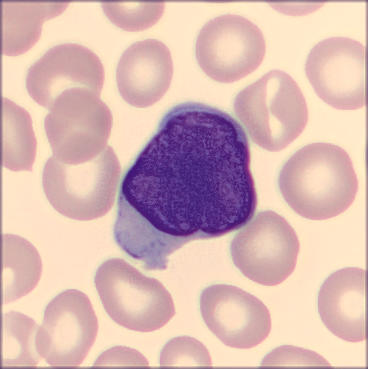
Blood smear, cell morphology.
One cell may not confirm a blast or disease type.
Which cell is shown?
The cell is a Sézary cell.